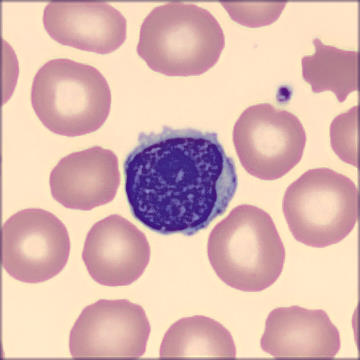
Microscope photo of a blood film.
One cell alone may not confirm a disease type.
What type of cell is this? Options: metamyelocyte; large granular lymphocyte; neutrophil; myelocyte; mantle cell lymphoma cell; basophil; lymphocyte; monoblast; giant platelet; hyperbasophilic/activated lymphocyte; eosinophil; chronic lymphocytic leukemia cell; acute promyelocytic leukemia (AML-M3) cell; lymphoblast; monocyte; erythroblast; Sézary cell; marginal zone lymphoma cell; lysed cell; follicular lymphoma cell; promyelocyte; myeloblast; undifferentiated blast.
The cell is a chronic lymphocytic leukemia cell.